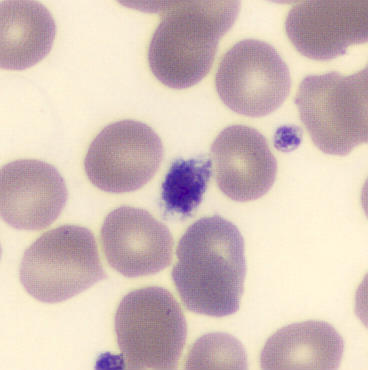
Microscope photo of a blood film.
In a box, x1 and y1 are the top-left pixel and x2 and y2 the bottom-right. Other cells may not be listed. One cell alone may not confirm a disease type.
x1=134 y1=145 x2=233 y2=217: giant platelet